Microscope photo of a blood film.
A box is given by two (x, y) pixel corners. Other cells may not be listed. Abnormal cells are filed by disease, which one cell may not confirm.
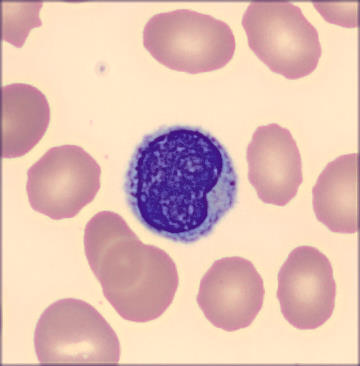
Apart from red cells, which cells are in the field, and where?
Lymphocyte: (123, 123)-(239, 245)